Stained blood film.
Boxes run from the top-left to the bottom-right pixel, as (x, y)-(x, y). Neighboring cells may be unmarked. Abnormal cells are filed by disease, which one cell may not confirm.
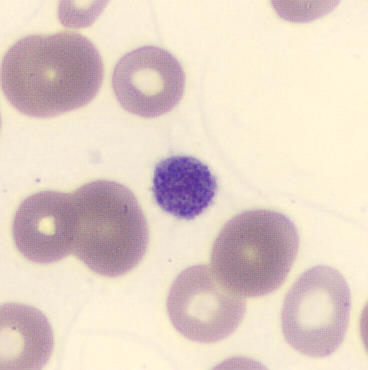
(151, 154)-(219, 221): giant platelet